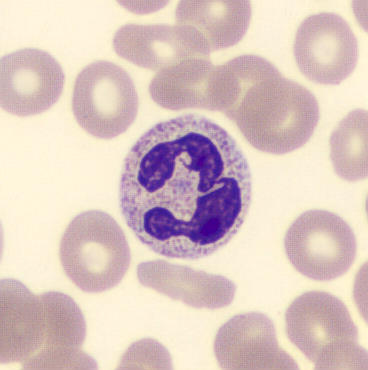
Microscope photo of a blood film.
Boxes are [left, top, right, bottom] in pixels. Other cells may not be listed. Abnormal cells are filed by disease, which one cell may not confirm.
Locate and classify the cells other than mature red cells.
Neutrophil: [116, 112, 256, 263]